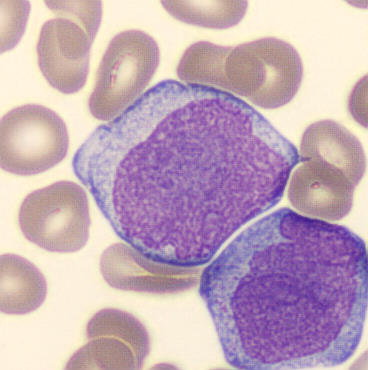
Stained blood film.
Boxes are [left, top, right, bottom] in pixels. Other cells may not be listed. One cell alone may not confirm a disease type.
Monoblast: [77, 75, 296, 273]
Monoblast: [208, 220, 368, 370]